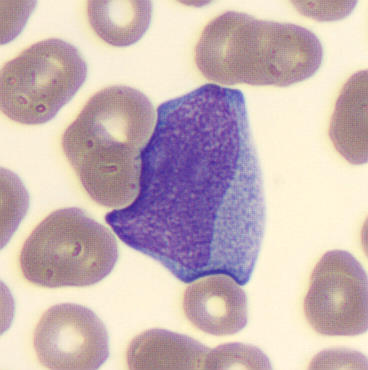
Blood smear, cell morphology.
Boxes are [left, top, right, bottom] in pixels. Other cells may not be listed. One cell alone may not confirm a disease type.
Myeloblast: [107, 82, 270, 291]